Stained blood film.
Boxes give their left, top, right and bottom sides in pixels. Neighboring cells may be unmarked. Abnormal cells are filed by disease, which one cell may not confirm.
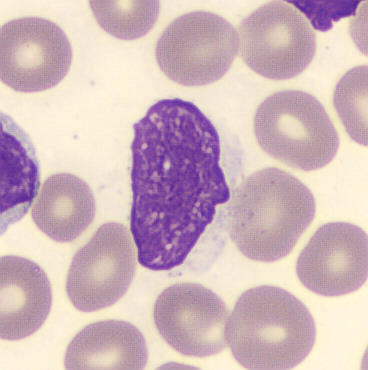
Lysed cell: left=125, top=96, right=241, bottom=279